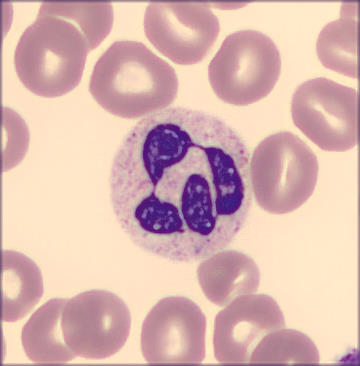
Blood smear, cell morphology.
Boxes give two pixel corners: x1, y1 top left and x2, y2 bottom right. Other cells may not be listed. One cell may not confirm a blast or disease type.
x1=107 y1=105 x2=249 y2=263: neutrophil